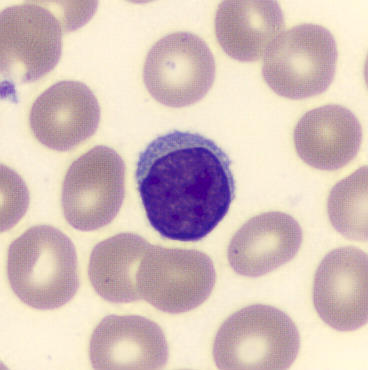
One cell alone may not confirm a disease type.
Peripheral blood smear.
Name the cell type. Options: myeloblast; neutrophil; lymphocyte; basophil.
The cell is a lymphocyte.